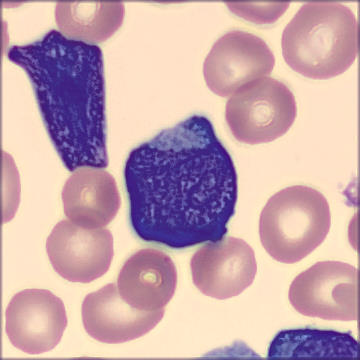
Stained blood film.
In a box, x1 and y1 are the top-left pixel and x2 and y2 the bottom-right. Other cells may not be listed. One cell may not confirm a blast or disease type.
Lymphoblast: x1=14 y1=33 x2=137 y2=170
Lymphoblast: x1=122 y1=113 x2=240 y2=252